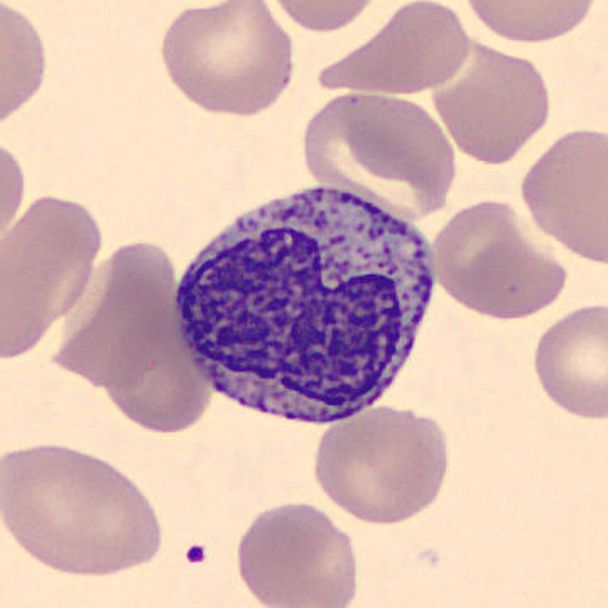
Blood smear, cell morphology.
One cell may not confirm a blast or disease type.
Metamyelocyte.